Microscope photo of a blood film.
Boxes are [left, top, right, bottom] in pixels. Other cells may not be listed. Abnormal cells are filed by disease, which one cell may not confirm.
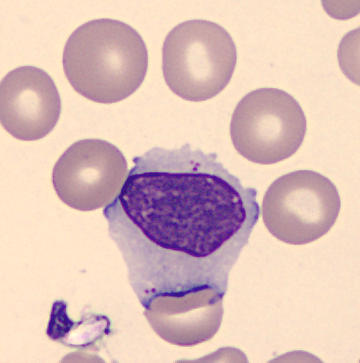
[101, 140, 258, 340]: large granular lymphocyte